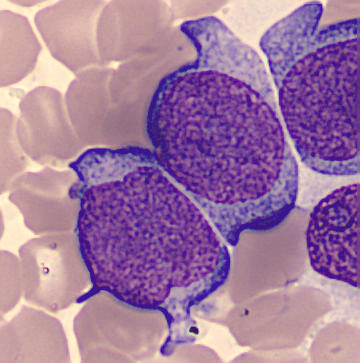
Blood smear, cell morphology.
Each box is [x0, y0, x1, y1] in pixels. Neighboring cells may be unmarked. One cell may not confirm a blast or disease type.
Monoblast: [70, 145, 227, 315]
Monoblast: [136, 10, 315, 244]